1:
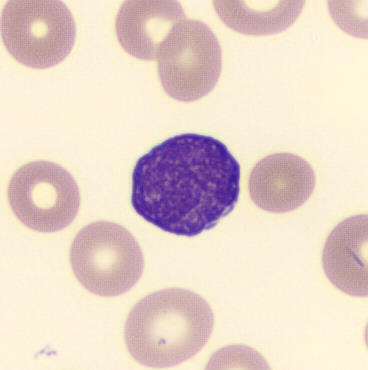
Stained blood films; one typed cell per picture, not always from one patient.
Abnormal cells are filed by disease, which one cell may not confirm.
Mantle cell lymphoma cell.
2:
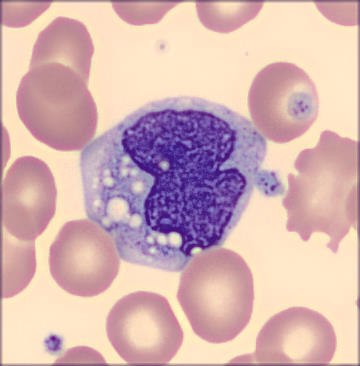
Monocyte.